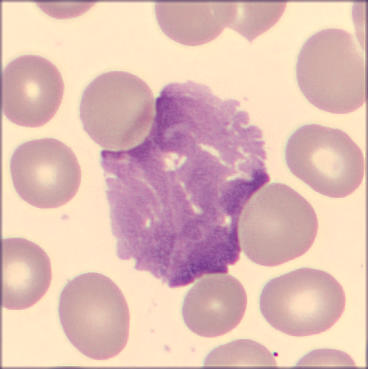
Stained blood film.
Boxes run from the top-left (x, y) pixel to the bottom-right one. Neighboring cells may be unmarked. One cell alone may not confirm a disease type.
(102, 84) to (268, 288): lysed cell